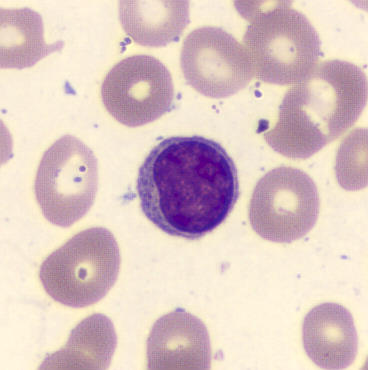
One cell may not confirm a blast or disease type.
Stained blood film.
Lymphocyte.